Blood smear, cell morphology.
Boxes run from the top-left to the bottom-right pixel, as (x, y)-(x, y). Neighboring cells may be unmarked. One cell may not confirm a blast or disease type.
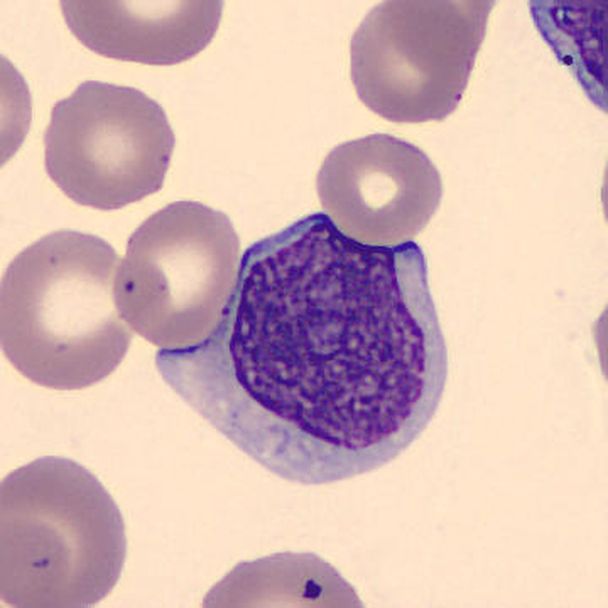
(162, 208)-(452, 490): myeloblast